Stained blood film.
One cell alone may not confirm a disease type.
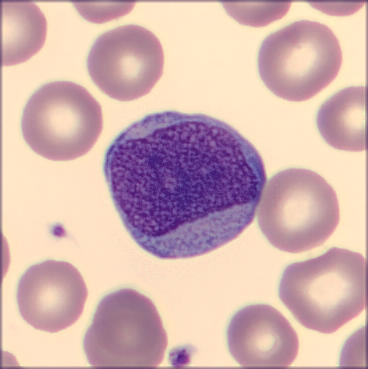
Monoblast.